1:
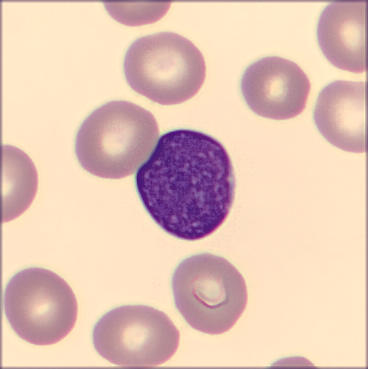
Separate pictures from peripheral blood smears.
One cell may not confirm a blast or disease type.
Lymphoblast.
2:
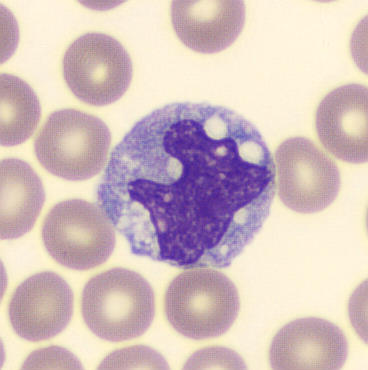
Monocyte.
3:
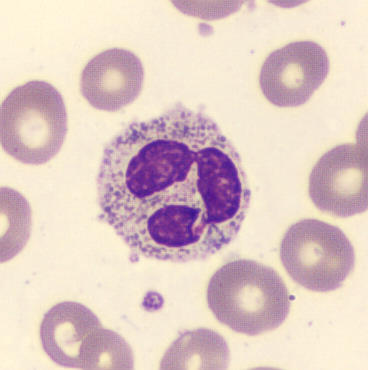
Neutrophil.
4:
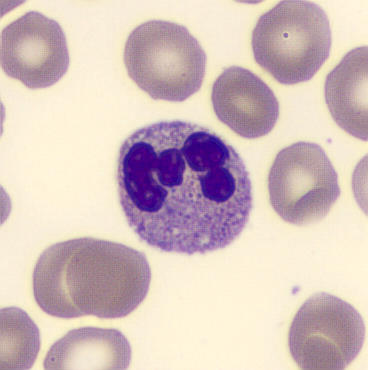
Neutrophil.
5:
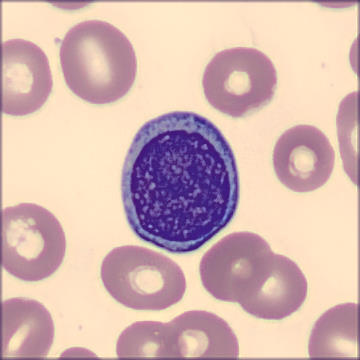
Mantle cell lymphoma cell.
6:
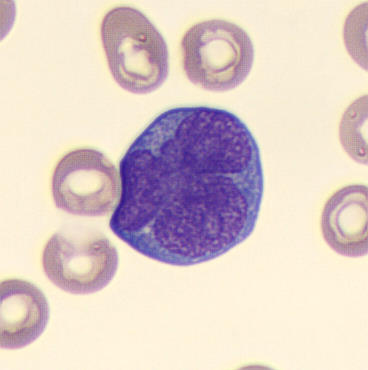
Acute promyelocytic leukemia (AML-M3) cell.